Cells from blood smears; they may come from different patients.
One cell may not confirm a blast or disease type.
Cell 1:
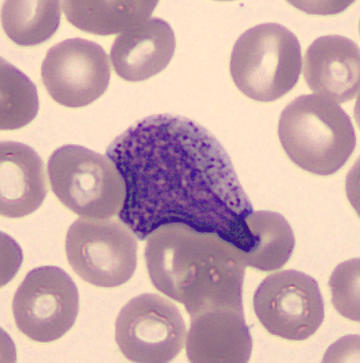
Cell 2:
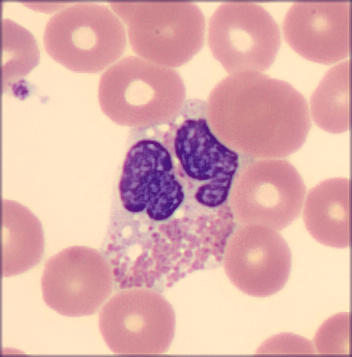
Cell 1: myelocyte
Cell 2: eosinophil